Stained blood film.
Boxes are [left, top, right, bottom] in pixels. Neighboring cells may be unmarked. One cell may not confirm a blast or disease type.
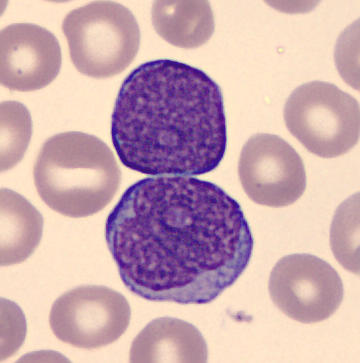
[101, 173, 255, 307]: lymphoblast
[109, 57, 226, 178]: lymphoblast